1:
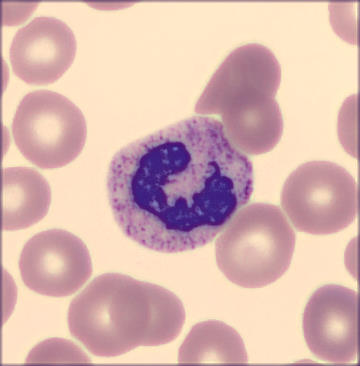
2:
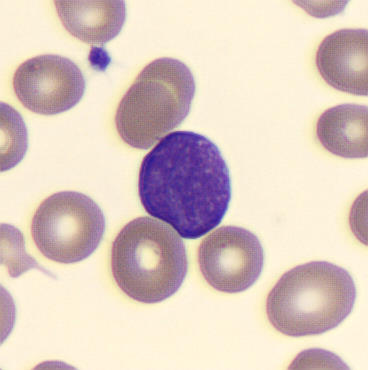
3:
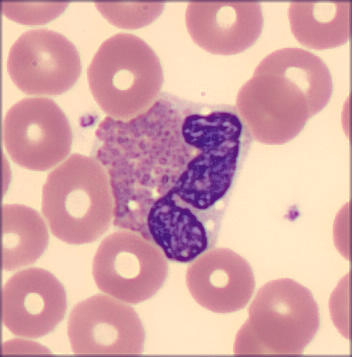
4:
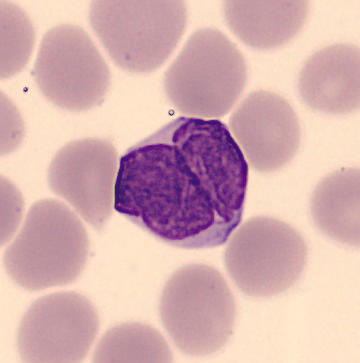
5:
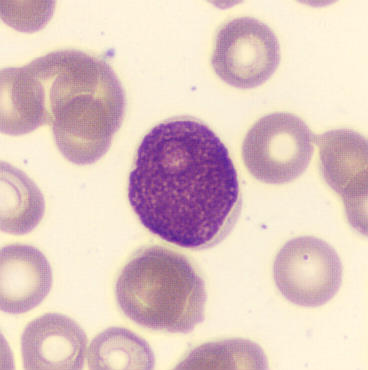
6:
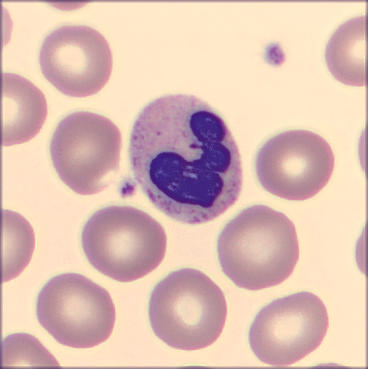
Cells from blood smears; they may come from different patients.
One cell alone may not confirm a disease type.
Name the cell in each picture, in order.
1: neutrophil
2: lymphoblast
3: eosinophil
4: Sézary cell
5: lymphoblast
6: neutrophil